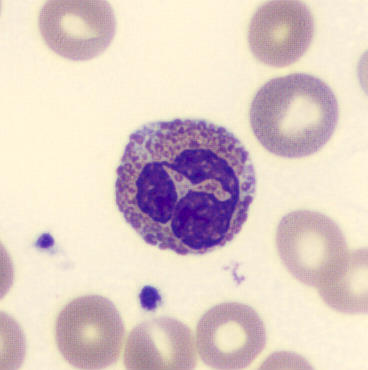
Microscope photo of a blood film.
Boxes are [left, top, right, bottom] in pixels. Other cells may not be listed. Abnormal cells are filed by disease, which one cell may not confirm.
[112, 114, 259, 260]: eosinophil